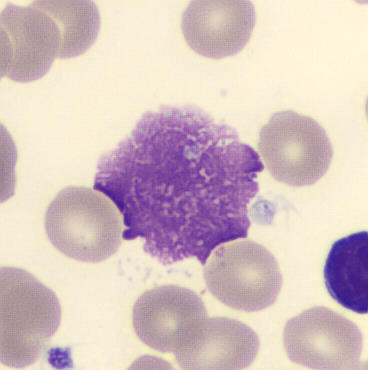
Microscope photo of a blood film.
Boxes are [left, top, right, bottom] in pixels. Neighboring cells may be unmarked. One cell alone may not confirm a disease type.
Lysed cell: [94, 103, 263, 267]